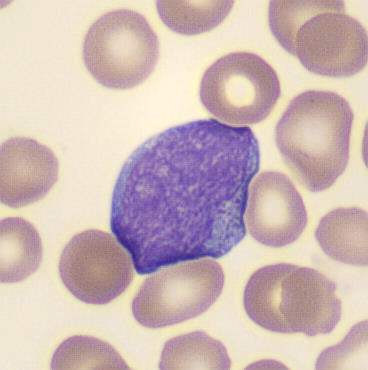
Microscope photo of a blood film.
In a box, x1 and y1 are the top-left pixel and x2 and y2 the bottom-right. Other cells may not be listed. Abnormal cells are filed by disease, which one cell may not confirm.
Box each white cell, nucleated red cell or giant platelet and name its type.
Myeloblast: x1=105 y1=115 x2=263 y2=277